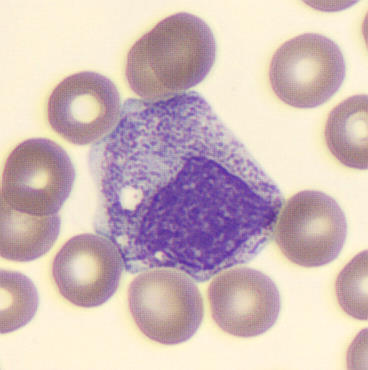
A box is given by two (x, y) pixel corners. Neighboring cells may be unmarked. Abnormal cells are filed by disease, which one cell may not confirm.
Blood smear, cell morphology.
Myelocyte: (88, 81)-(285, 286)